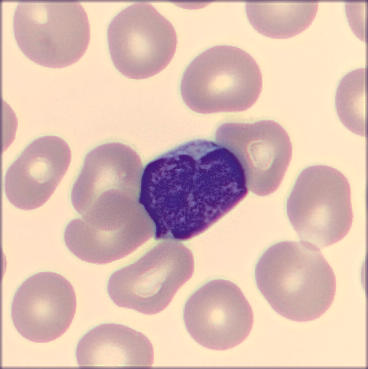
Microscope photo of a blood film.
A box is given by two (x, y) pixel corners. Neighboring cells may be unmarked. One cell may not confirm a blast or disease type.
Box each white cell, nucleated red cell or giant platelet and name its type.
Chronic lymphocytic leukemia cell: (137, 135)-(248, 241)